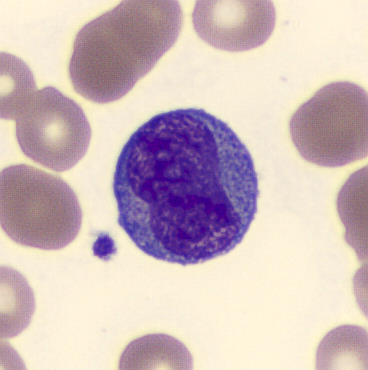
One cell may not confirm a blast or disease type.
Microscope photo of a blood film.
Monoblast.